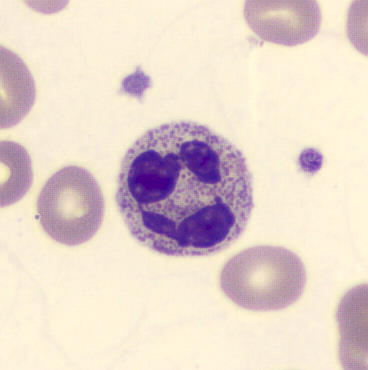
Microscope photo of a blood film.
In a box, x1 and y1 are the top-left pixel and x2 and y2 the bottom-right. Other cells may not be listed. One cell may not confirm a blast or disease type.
x1=113 y1=118 x2=257 y2=261: neutrophil